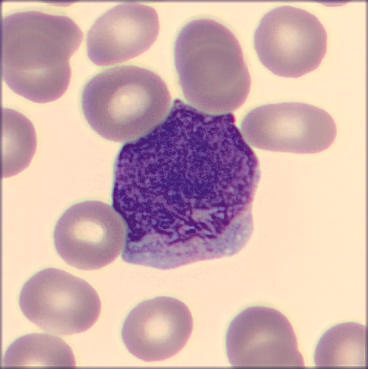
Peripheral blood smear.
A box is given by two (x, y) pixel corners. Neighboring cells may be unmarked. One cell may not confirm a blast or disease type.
Acute promyelocytic leukemia (AML-M3) cell: (108, 101)-(260, 270)